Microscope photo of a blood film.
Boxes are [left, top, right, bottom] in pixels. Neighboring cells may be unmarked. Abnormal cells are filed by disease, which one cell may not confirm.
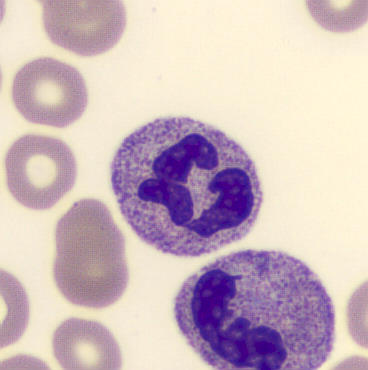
Neutrophil: [108, 113, 266, 261]